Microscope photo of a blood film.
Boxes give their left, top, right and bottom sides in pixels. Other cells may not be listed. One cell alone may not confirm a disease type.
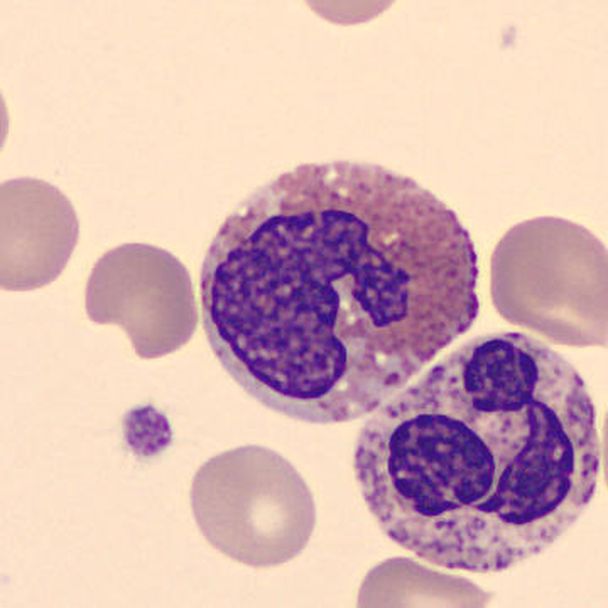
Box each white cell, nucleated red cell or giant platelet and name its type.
Eosinophil: left=205, top=120, right=473, bottom=404
Neutrophil: left=352, top=329, right=606, bottom=578